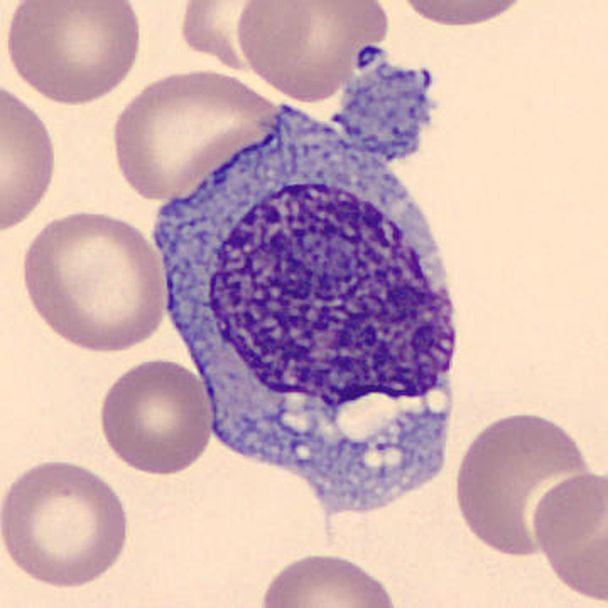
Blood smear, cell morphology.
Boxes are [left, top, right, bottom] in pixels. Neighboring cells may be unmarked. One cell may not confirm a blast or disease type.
Monoblast: [154, 40, 461, 475]